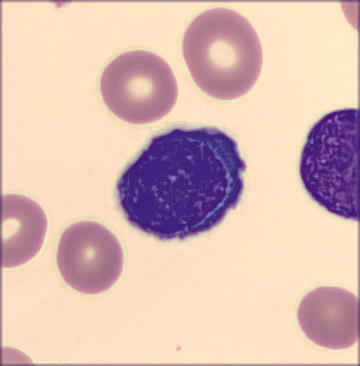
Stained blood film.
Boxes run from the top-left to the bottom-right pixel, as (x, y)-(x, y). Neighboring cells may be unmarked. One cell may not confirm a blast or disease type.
Erythroblast: (115, 123)-(246, 242)